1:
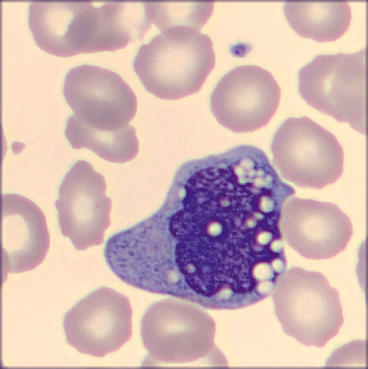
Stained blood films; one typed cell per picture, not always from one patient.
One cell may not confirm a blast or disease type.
Monocyte.
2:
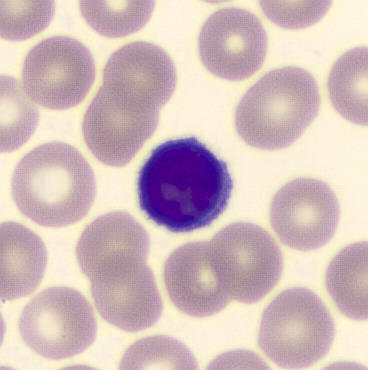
Lymphocyte.